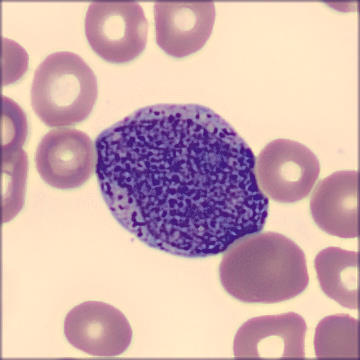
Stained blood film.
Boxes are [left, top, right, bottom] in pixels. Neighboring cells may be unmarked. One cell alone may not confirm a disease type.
[91, 101, 269, 260]: acute promyelocytic leukemia (AML-M3) cell